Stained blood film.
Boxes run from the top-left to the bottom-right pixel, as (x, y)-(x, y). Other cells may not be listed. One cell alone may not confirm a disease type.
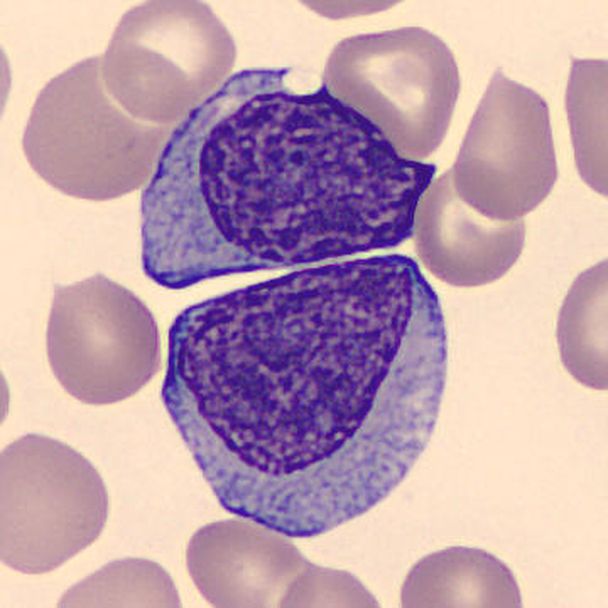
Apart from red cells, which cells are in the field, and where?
Monoblast: (114, 92)-(434, 256)
Monoblast: (144, 271)-(450, 608)